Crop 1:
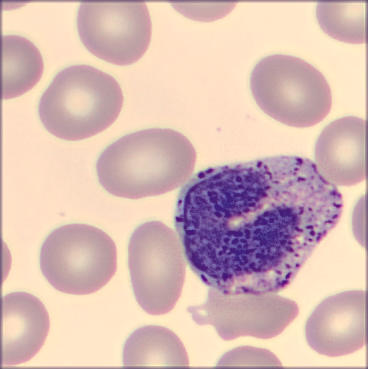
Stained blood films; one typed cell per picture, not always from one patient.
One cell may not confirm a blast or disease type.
Basophil.
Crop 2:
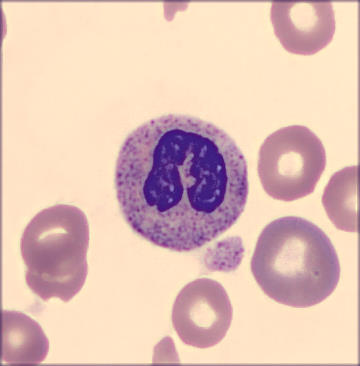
Neutrophil.